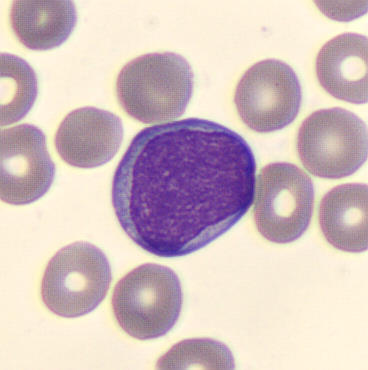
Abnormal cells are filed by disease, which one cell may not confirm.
Stained blood film.
The cell is a myeloblast.